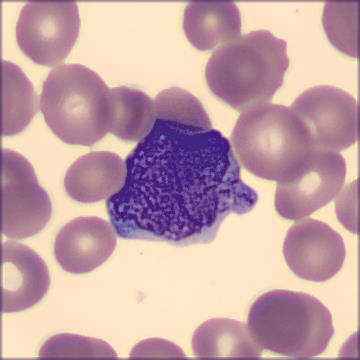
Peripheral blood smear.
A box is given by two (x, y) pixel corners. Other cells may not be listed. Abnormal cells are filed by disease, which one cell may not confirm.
Acute promyelocytic leukemia (AML-M3) cell: (105, 91)-(243, 249)